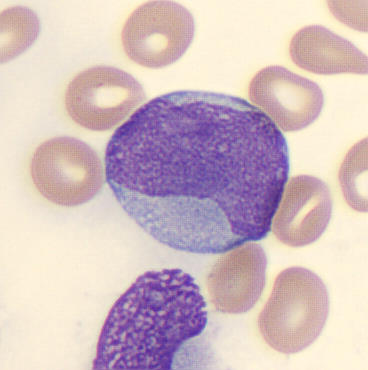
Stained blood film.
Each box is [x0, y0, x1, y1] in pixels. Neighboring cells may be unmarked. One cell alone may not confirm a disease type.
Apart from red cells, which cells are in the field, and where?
Myeloblast: [100, 85, 293, 258]
Lysed cell: [106, 275, 217, 364]